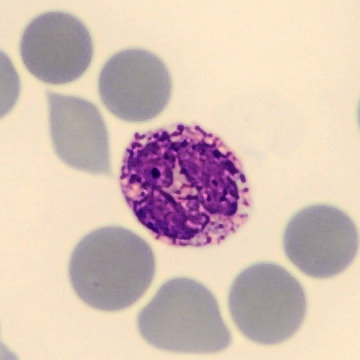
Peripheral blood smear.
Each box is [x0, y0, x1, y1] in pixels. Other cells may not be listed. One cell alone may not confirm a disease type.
Basophil: [117, 119, 254, 253]